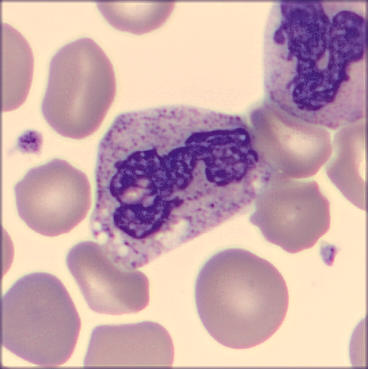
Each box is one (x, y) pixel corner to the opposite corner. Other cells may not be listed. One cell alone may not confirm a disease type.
Peripheral blood smear.
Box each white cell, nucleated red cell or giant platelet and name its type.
Neutrophil: (92, 101) to (263, 267)
Neutrophil: (248, 3) to (359, 126)